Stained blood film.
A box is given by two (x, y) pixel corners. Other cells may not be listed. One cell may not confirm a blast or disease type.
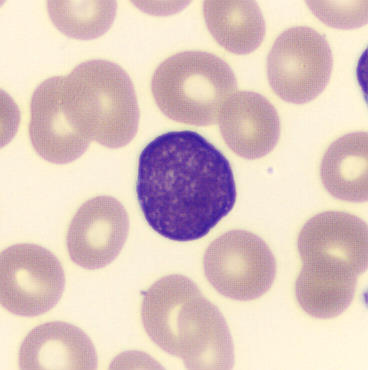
Mantle cell lymphoma cell: (133, 126)-(238, 242)